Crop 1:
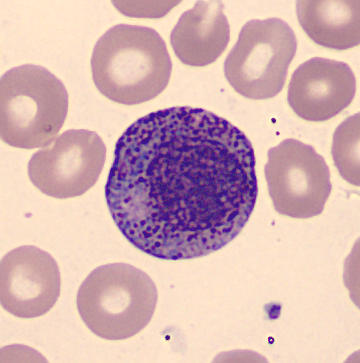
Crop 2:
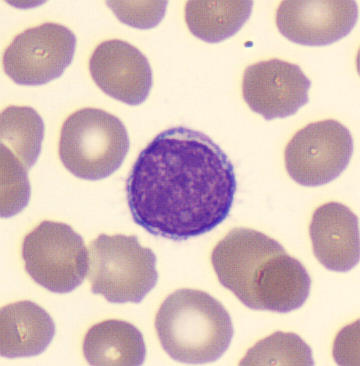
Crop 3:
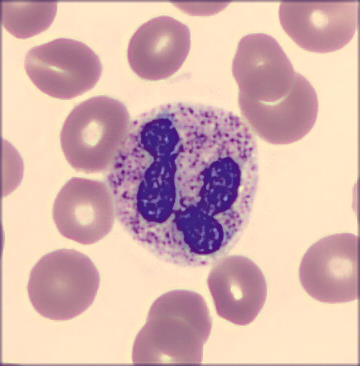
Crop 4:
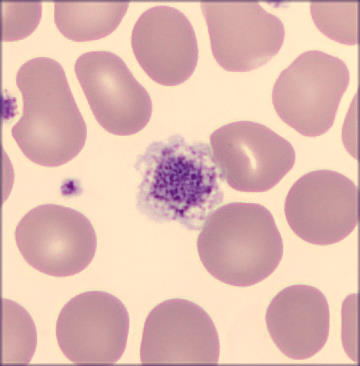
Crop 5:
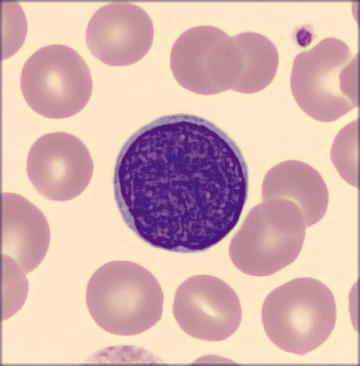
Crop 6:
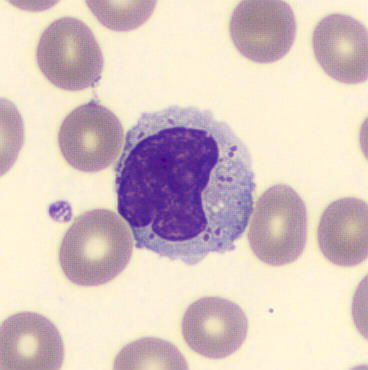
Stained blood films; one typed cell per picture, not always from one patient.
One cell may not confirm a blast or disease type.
Crop 1: promyelocyte
Crop 2: lymphocyte
Crop 3: neutrophil
Crop 4: giant platelet
Crop 5: Sézary cell
Crop 6: large granular lymphocyte